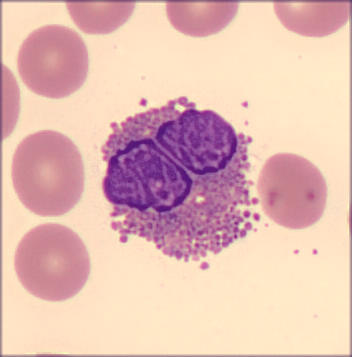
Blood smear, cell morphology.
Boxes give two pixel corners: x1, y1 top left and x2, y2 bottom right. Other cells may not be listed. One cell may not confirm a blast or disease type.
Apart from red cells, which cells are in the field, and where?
Eosinophil: x1=100 y1=97 x2=254 y2=265